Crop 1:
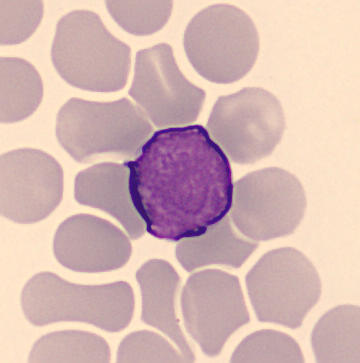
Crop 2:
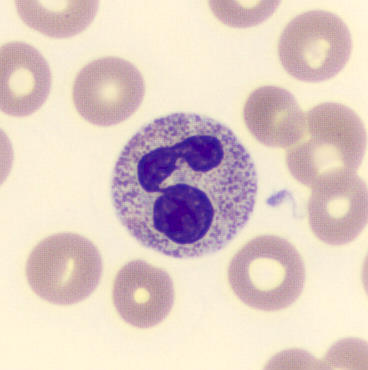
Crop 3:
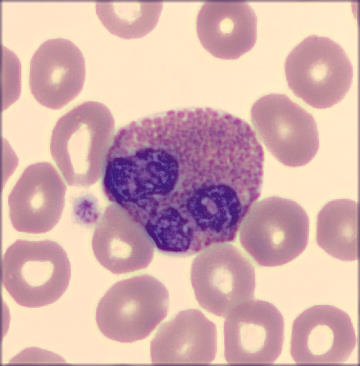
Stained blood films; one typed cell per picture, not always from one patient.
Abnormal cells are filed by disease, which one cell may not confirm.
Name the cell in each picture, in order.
Crop 1: follicular lymphoma cell
Crop 2: neutrophil
Crop 3: eosinophil